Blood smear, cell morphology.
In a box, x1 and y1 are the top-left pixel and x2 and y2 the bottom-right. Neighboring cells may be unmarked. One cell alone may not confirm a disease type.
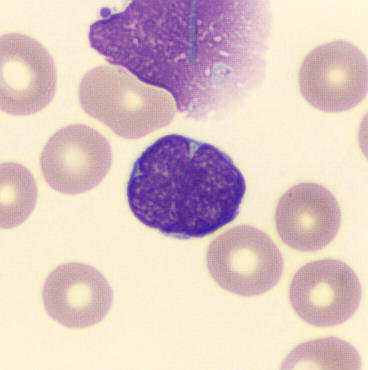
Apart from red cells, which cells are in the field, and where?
Lysed cell: x1=64 y1=0 x2=258 y2=106
Mantle cell lymphoma cell: x1=124 y1=131 x2=248 y2=241